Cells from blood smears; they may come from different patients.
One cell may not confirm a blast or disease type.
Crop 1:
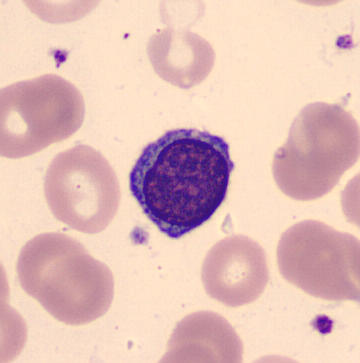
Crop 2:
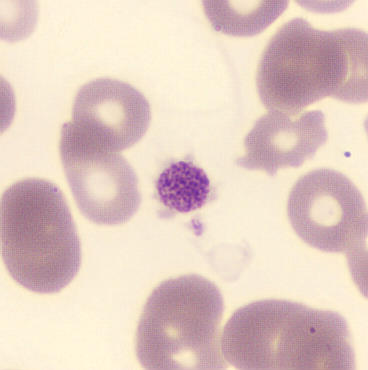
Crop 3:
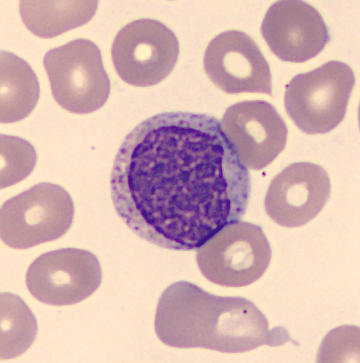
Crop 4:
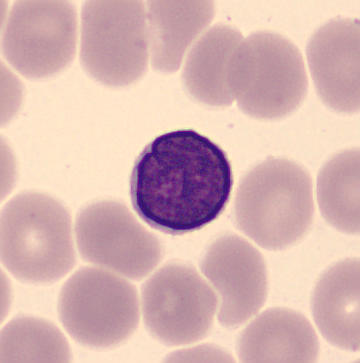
Crop 1: marginal zone lymphoma cell
Crop 2: giant platelet
Crop 3: myelocyte
Crop 4: Sézary cell